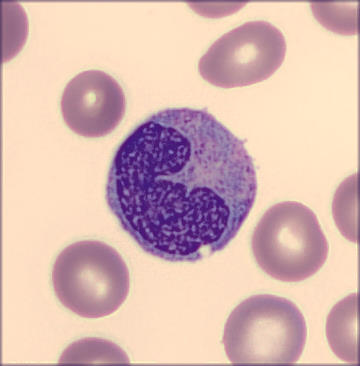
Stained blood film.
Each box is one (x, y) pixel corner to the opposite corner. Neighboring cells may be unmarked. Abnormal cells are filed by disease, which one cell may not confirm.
(103, 106) to (258, 264): monocyte